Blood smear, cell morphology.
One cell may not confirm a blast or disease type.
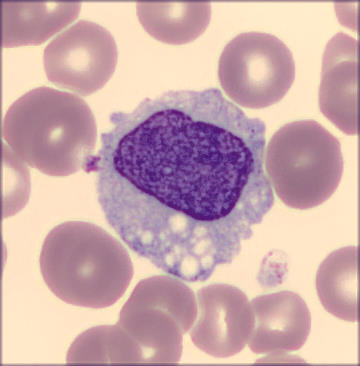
Cell type: monocyte.